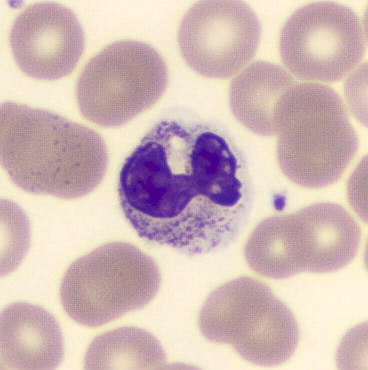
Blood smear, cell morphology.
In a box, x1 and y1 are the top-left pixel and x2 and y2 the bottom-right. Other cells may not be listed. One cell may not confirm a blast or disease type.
Neutrophil: x1=115 y1=110 x2=254 y2=257